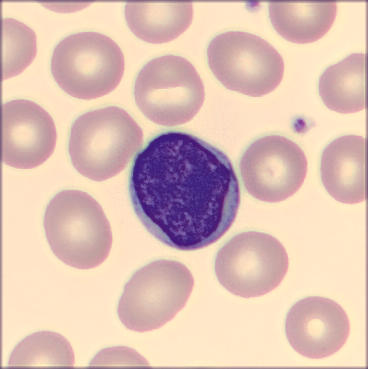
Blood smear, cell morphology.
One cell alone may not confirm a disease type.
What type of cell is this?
The cell is a chronic lymphocytic leukemia cell.